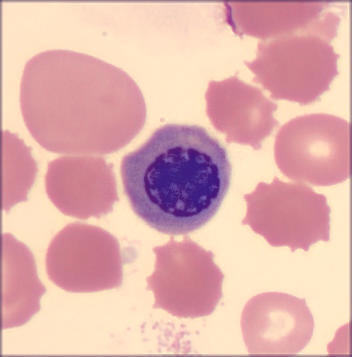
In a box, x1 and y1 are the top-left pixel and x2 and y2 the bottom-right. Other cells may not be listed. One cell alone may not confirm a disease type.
Stained blood film.
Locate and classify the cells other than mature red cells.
Erythroblast: x1=122 y1=121 x2=232 y2=234